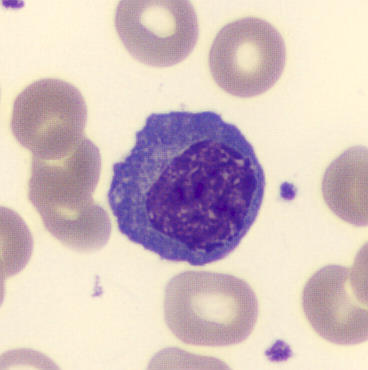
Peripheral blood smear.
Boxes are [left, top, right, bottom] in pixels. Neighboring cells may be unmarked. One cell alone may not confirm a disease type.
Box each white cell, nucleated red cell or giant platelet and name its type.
Hyperbasophilic/activated lymphocyte: [105, 107, 268, 268]